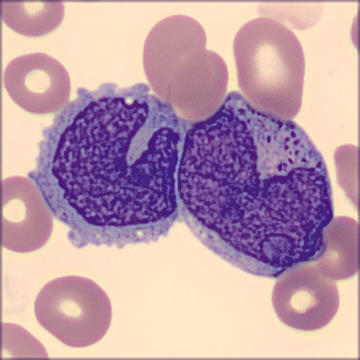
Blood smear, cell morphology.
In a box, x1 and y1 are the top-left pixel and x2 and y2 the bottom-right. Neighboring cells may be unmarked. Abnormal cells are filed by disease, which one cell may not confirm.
Monocyte: x1=16 y1=54 x2=163 y2=246
Acute promyelocytic leukemia (AML-M3) cell: x1=173 y1=90 x2=334 y2=279